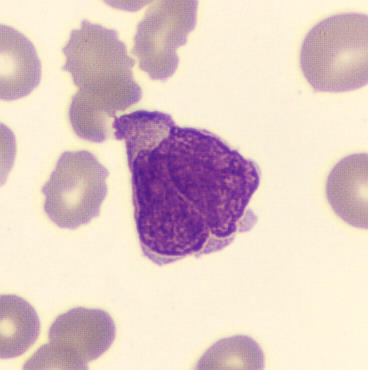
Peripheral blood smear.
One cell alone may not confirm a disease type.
Acute promyelocytic leukemia (AML-M3) cell.